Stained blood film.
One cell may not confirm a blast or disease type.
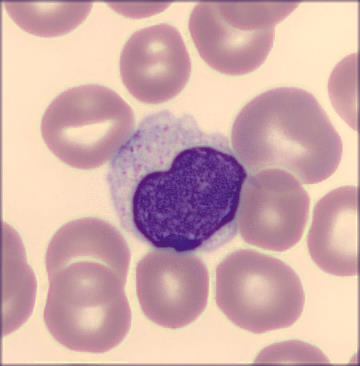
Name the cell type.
The cell is a large granular lymphocyte.